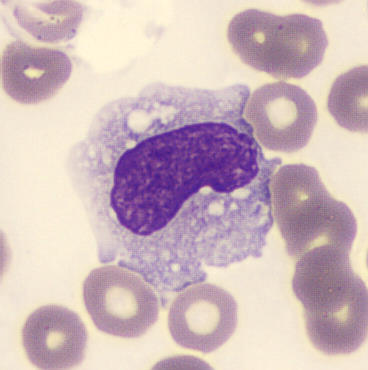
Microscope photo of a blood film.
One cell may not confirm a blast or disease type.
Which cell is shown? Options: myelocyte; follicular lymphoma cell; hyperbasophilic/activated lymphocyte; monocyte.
The cell is a monocyte.